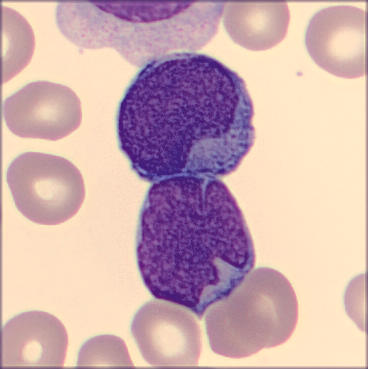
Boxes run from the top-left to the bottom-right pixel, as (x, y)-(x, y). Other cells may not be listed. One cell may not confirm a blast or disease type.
Peripheral blood smear.
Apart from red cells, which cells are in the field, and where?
Myeloblast: (113, 50)-(255, 187)
Myeloblast: (132, 173)-(255, 317)